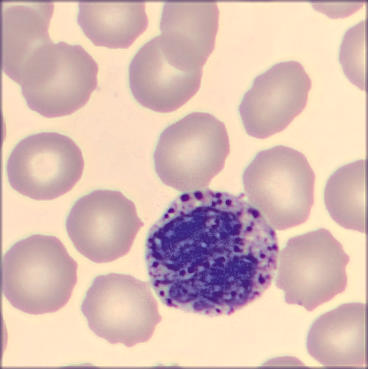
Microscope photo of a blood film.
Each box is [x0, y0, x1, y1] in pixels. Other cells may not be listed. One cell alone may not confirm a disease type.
Basophil: [142, 186, 278, 319]